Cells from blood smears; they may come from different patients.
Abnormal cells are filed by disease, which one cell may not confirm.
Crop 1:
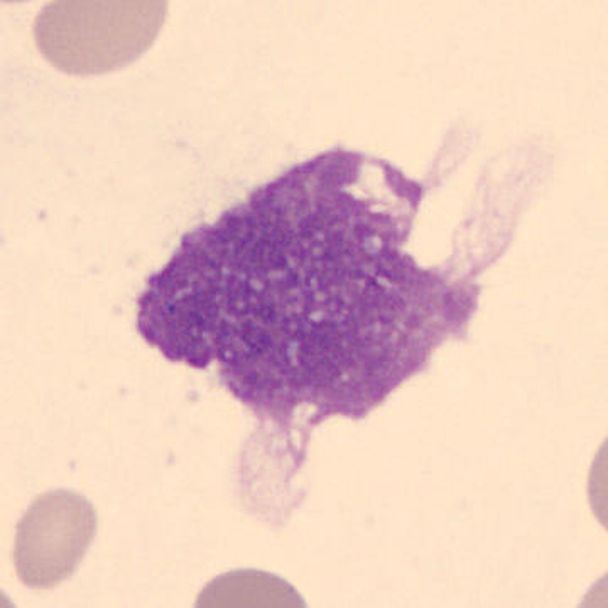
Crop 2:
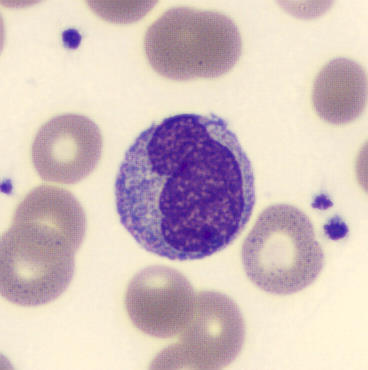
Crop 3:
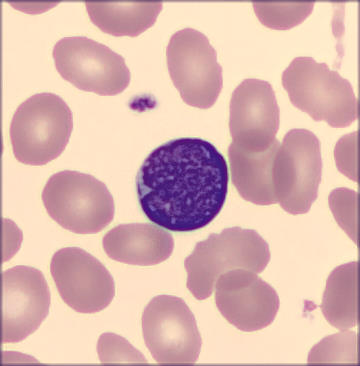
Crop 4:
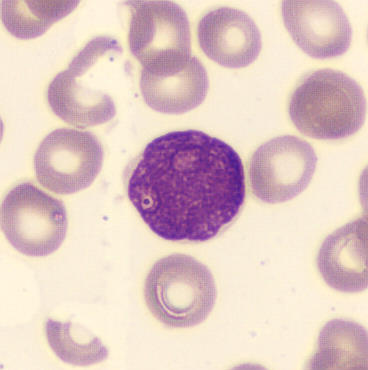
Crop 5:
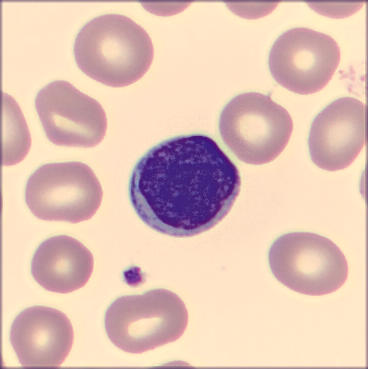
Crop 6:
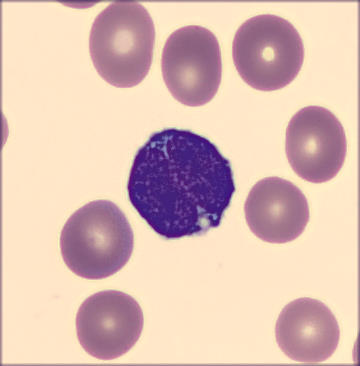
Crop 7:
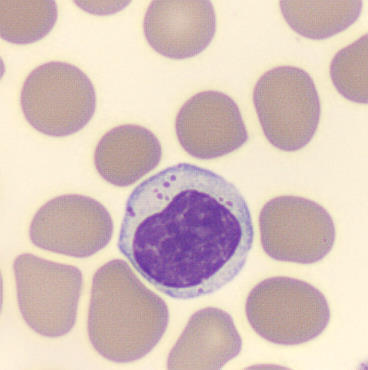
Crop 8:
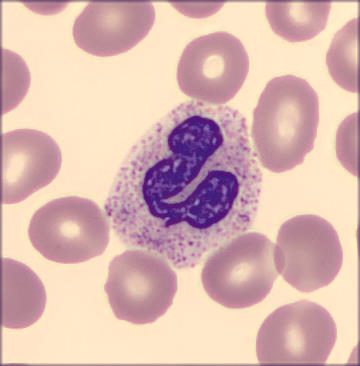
Crop 1: lysed cell
Crop 2: monocyte
Crop 3: lymphoblast
Crop 4: lymphoblast
Crop 5: chronic lymphocytic leukemia cell
Crop 6: follicular lymphoma cell
Crop 7: large granular lymphocyte
Crop 8: neutrophil